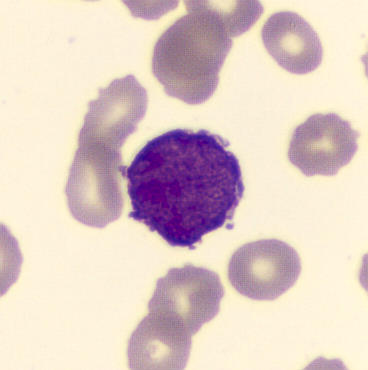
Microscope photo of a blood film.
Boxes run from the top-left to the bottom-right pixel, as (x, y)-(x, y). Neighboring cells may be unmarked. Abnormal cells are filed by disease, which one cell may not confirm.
(126, 125)-(246, 249): acute promyelocytic leukemia (AML-M3) cell